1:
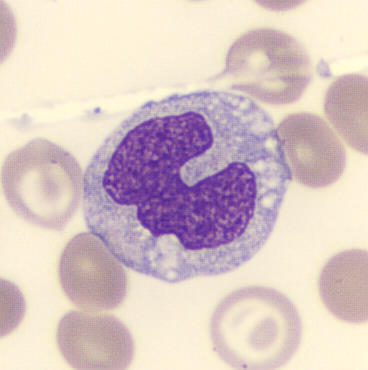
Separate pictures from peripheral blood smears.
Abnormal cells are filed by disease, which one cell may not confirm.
Monocyte.
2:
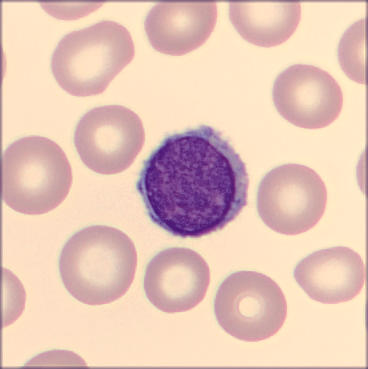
Marginal zone lymphoma cell.
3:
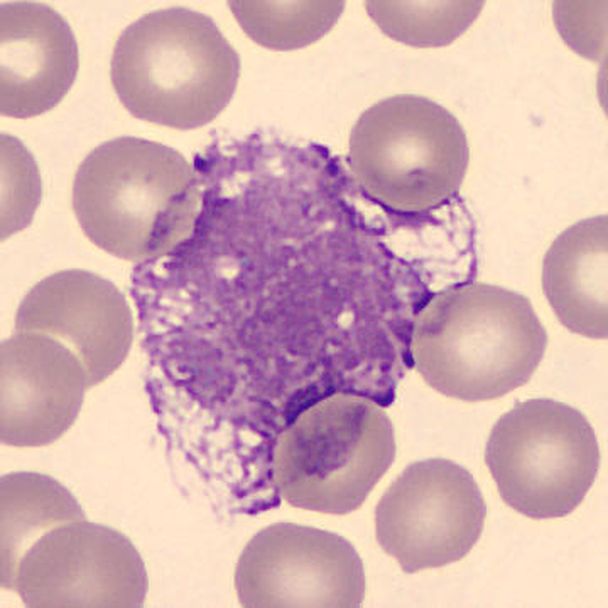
Lysed cell.